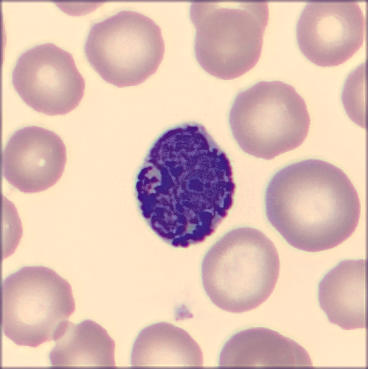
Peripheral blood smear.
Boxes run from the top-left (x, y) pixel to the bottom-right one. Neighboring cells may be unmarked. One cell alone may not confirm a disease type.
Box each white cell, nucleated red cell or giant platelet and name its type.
Basophil: (133, 120) to (236, 248)